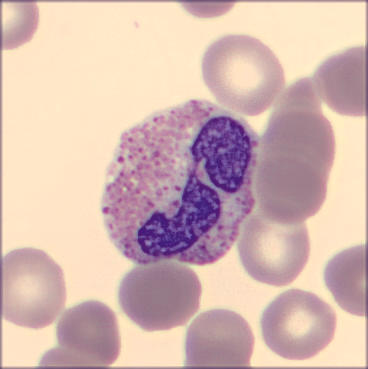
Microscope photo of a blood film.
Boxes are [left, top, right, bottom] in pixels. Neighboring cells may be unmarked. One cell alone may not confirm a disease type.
Eosinophil: [99, 97, 259, 268]